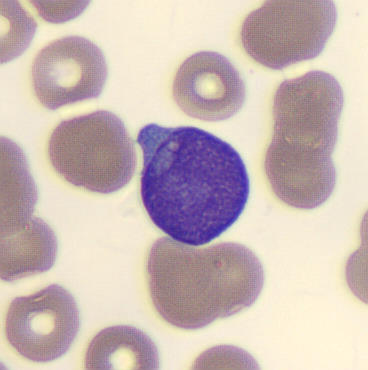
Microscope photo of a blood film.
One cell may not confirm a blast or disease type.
Undifferentiated blast.